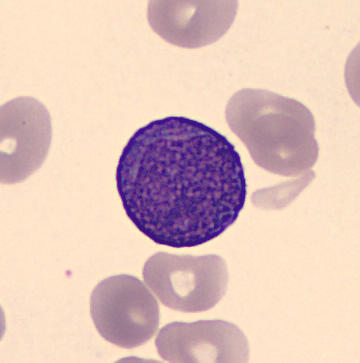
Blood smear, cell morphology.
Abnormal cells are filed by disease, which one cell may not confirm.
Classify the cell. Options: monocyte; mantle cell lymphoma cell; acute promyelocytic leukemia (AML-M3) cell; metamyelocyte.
Acute promyelocytic leukemia (AML-M3) cell.